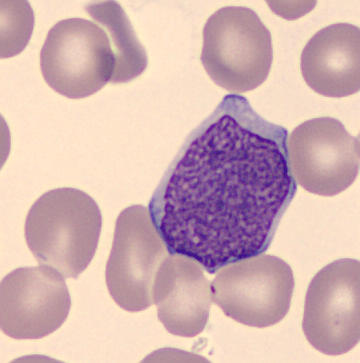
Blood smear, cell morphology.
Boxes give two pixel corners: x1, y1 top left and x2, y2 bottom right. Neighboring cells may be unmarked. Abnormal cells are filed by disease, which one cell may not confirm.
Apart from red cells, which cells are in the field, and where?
Mantle cell lymphoma cell: x1=147 y1=94 x2=298 y2=274